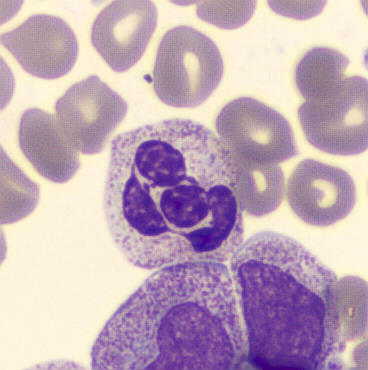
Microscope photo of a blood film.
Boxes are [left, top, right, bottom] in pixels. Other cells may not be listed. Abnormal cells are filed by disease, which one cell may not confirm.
Neutrophil: [102, 100, 268, 261]